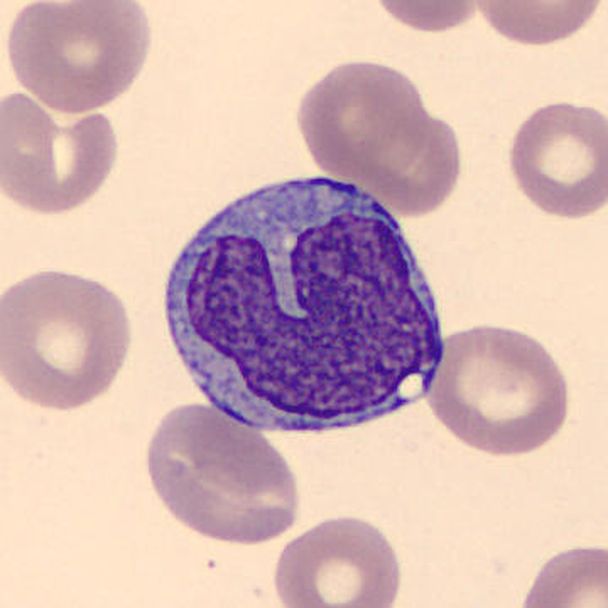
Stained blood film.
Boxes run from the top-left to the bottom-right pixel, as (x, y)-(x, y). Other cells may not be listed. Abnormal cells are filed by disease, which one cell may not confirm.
(160, 170)-(442, 434): monoblast